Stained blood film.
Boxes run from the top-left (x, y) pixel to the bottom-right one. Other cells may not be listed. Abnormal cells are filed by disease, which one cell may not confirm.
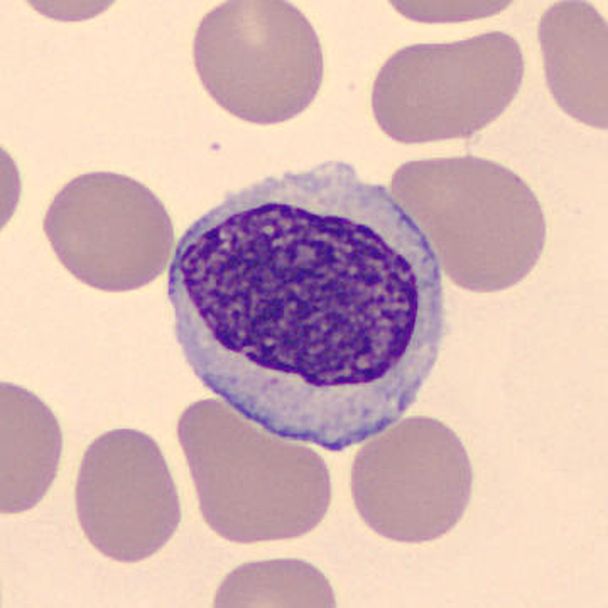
Marginal zone lymphoma cell: (164, 161) to (451, 455)